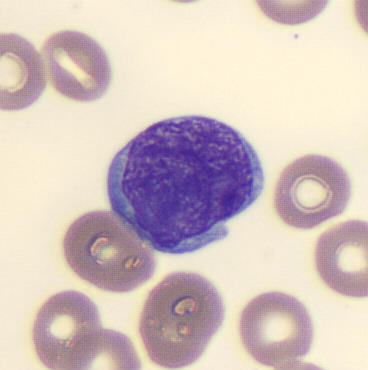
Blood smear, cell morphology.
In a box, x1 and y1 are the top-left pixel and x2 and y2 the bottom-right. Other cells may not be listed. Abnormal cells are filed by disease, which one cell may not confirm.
Lymphoblast: x1=104 y1=109 x2=268 y2=256